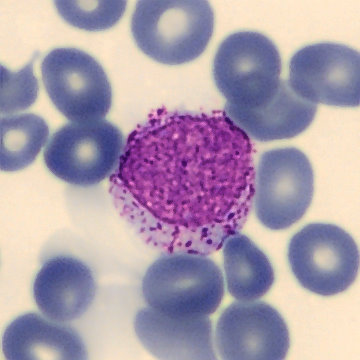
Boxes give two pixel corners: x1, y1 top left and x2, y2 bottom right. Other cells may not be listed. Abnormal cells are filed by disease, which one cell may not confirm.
Blood smear, cell morphology.
x1=108 y1=104 x2=258 y2=254: myelocyte